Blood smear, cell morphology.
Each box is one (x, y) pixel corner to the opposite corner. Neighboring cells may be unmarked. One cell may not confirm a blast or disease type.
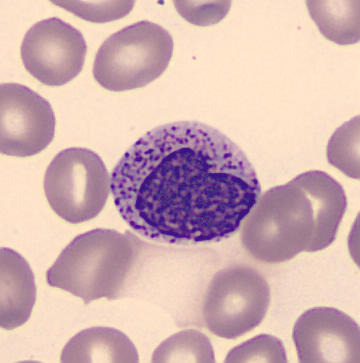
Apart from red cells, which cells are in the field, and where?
Metamyelocyte: (109, 118) to (261, 249)